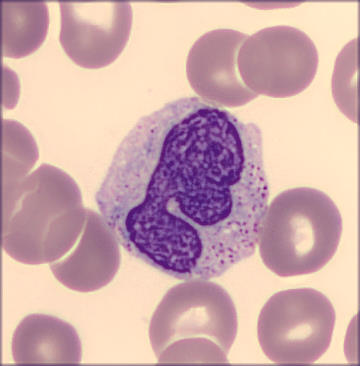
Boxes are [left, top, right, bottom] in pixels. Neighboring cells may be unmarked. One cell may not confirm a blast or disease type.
Blood smear, cell morphology.
[94, 96, 271, 280]: monocyte